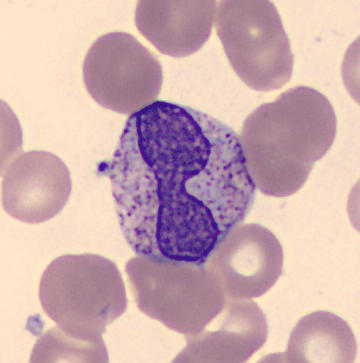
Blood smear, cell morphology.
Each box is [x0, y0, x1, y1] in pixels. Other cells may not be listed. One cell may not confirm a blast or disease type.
[108, 98, 254, 266]: metamyelocyte